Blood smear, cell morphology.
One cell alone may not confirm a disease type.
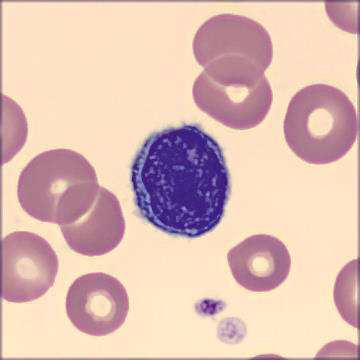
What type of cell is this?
Chronic lymphocytic leukemia cell.